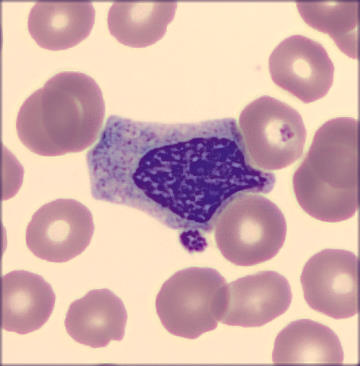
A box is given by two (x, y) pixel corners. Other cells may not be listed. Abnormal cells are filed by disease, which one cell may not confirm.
Microscope photo of a blood film.
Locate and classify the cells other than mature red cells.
Myelocyte: (84, 114)-(266, 232)